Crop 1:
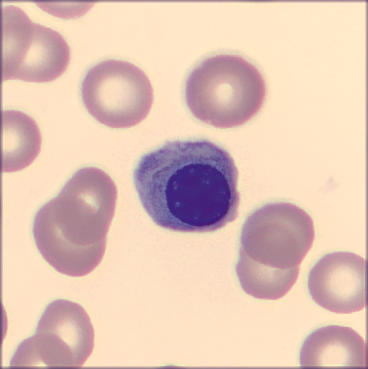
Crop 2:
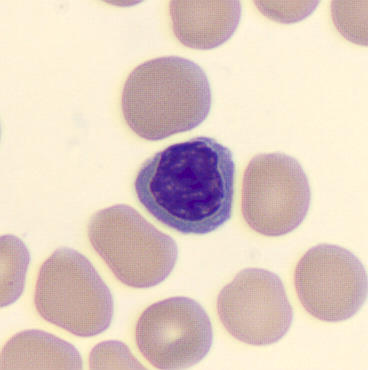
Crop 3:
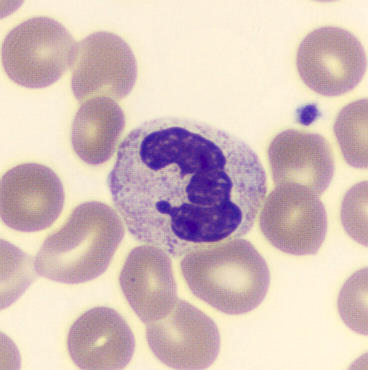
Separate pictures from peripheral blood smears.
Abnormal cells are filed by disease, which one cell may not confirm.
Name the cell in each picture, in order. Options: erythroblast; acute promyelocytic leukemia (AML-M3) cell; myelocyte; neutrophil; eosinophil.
Crop 1: erythroblast
Crop 2: erythroblast
Crop 3: neutrophil